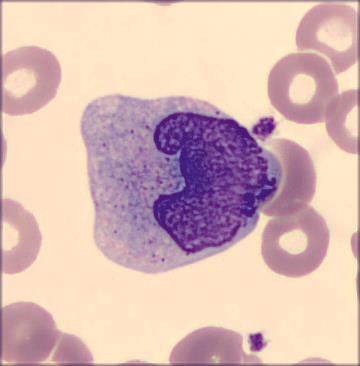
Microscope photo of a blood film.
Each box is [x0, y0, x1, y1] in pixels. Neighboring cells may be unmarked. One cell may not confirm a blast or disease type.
[79, 91, 276, 278]: monocyte